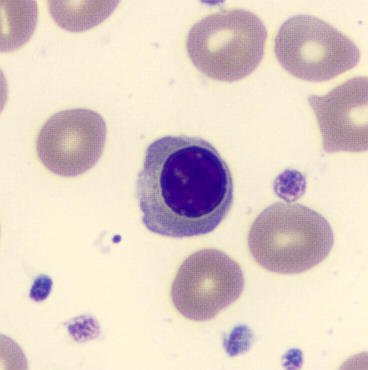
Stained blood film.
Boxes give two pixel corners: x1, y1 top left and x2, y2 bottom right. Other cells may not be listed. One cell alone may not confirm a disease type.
Erythroblast: x1=134 y1=132 x2=234 y2=240